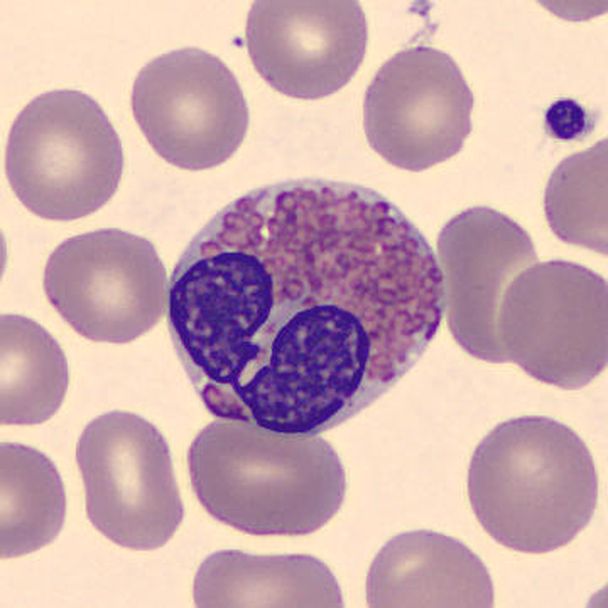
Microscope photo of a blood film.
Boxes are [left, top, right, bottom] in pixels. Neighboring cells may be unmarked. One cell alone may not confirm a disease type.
Eosinophil: [164, 173, 447, 440]